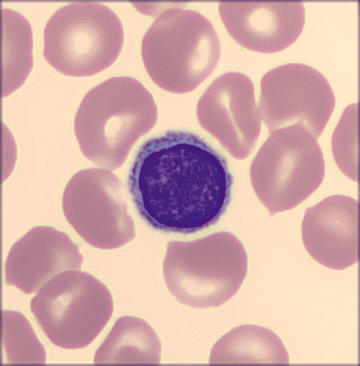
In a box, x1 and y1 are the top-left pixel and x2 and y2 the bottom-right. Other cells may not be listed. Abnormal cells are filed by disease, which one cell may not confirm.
Stained blood film.
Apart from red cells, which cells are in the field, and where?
Lymphocyte: x1=127 y1=127 x2=233 y2=235